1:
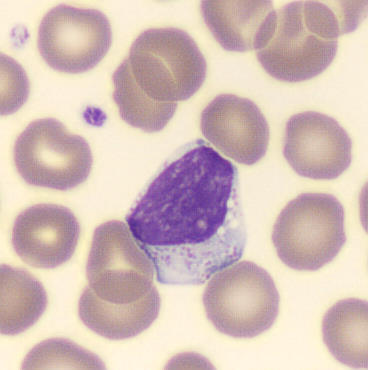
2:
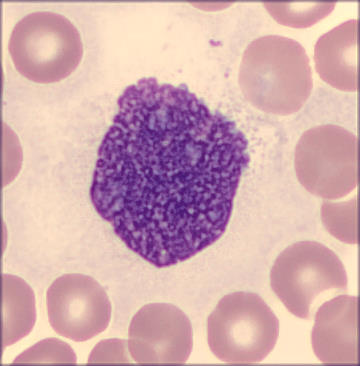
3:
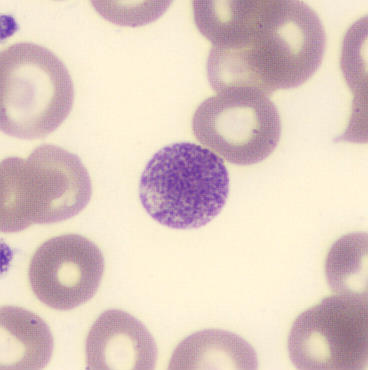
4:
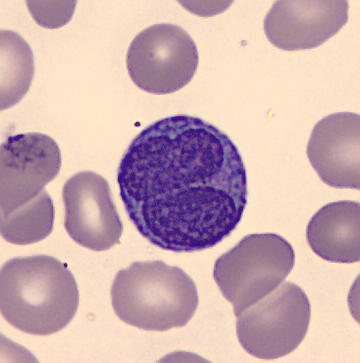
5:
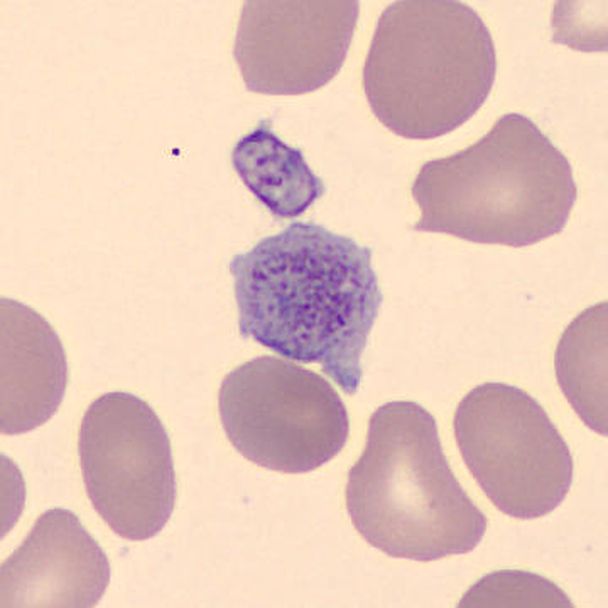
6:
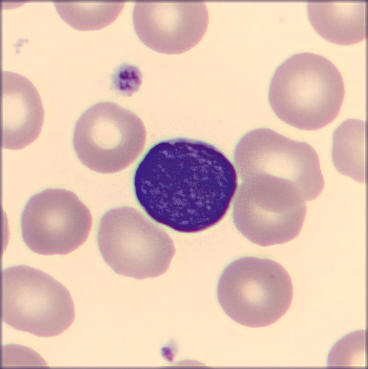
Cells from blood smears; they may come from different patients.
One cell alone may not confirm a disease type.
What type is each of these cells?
1: large granular lymphocyte
2: lysed cell
3: giant platelet
4: myeloblast
5: giant platelet
6: chronic lymphocytic leukemia cell